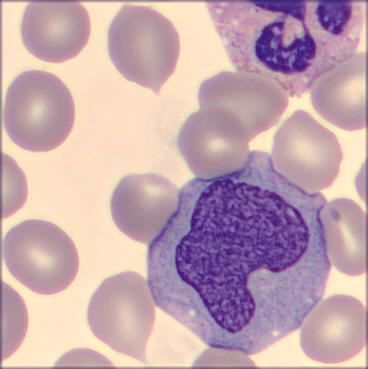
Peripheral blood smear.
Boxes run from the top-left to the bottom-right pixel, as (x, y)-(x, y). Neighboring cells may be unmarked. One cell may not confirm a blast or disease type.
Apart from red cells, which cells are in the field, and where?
Monocyte: (147, 151)-(329, 357)
Neutrophil: (202, 0)-(347, 85)